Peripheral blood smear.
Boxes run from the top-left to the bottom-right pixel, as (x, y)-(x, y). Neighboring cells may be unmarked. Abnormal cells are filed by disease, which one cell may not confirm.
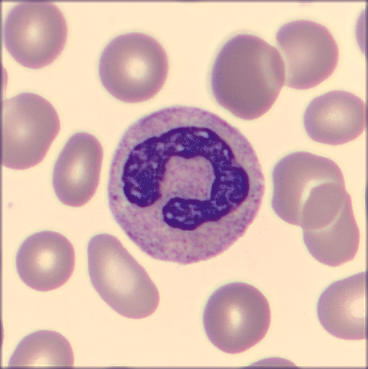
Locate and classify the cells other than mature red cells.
Neutrophil: (105, 105)-(265, 265)